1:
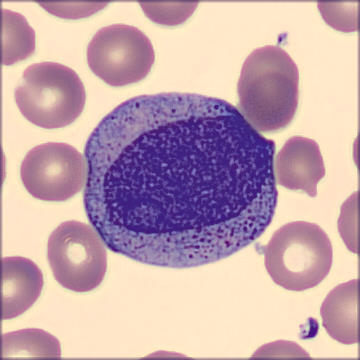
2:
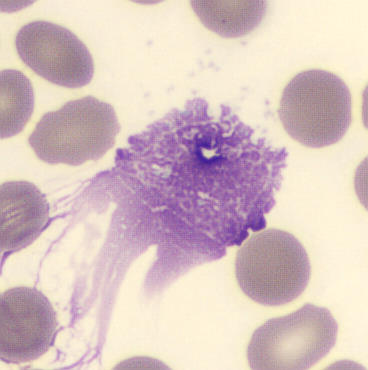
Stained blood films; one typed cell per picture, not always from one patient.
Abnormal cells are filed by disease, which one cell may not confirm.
1: acute promyelocytic leukemia (AML-M3) cell
2: lysed cell